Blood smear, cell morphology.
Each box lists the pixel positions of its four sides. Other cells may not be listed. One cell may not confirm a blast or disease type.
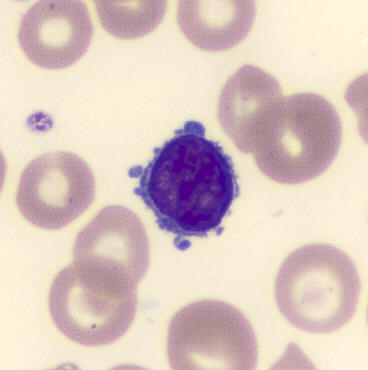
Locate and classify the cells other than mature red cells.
Lymphocyte: left=130, top=117, right=241, bottom=239